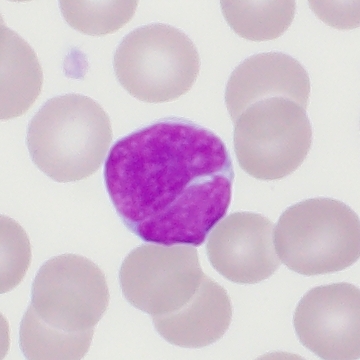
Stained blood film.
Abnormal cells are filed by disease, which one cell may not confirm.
Cell type: follicular lymphoma cell.